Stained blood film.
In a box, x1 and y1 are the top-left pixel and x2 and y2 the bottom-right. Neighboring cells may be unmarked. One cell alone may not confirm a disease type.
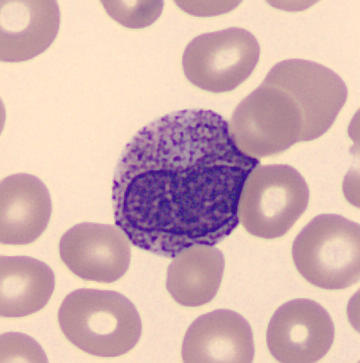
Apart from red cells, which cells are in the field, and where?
Metamyelocyte: x1=108 y1=108 x2=257 y2=259